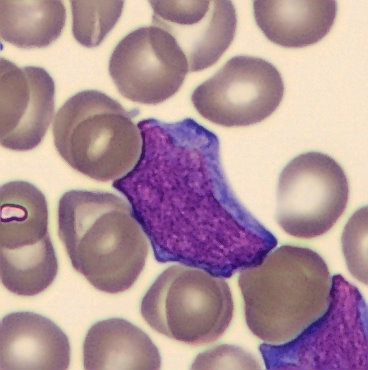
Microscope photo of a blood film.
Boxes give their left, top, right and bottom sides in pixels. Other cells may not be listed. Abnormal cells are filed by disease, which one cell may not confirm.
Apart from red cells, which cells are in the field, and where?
Undifferentiated blast: left=112, top=114, right=278, bottom=281
Undifferentiated blast: left=257, top=272, right=368, bottom=370